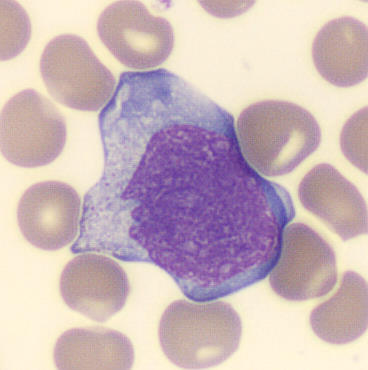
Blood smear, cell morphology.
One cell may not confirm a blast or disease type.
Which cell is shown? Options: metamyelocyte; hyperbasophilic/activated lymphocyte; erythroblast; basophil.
Hyperbasophilic/activated lymphocyte.